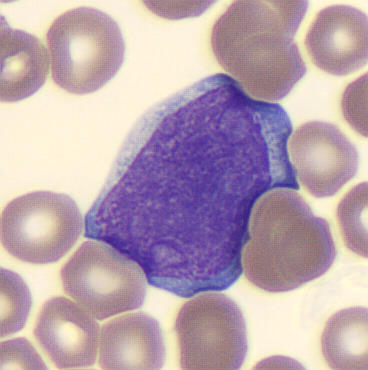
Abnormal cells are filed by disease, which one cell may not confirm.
Microscope photo of a blood film.
Undifferentiated blast.